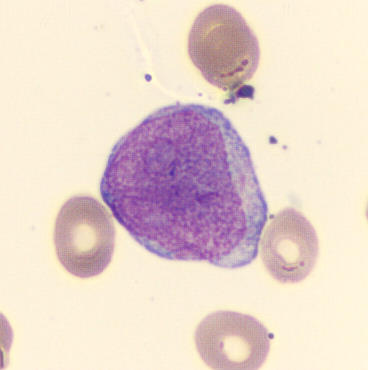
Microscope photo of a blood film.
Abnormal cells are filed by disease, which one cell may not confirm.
Acute promyelocytic leukemia (AML-M3) cell.